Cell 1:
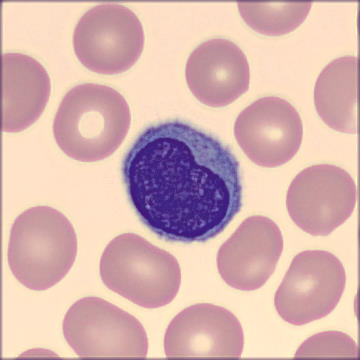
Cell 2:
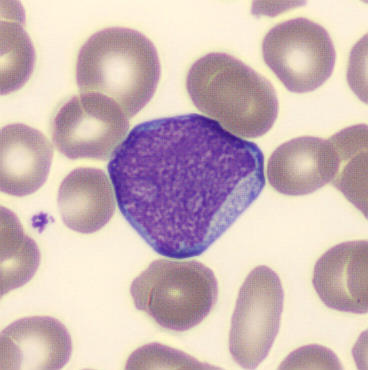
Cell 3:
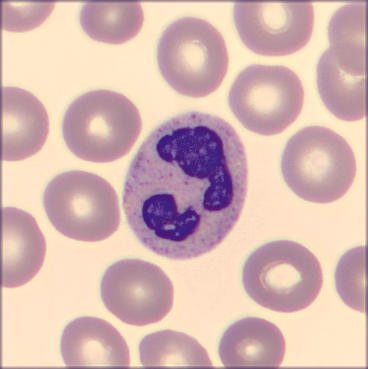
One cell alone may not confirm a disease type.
Separate pictures from peripheral blood smears.
Cell 1: large granular lymphocyte
Cell 2: myeloblast
Cell 3: neutrophil